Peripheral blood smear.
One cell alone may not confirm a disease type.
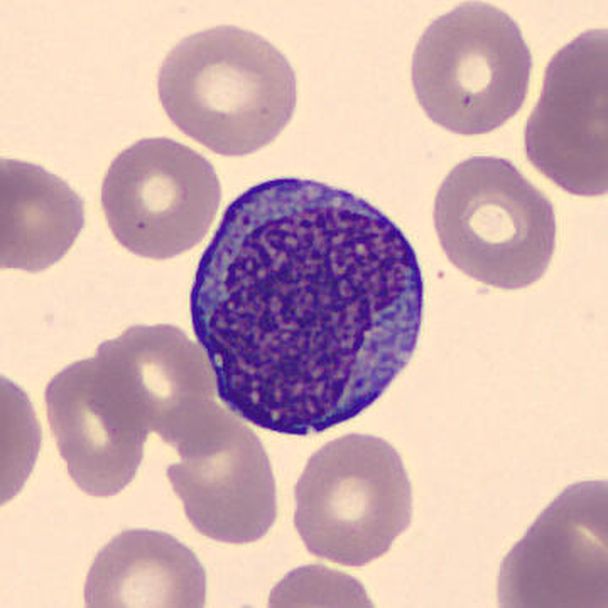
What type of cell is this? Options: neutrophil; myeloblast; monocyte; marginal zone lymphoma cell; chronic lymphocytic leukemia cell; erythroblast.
Myeloblast.